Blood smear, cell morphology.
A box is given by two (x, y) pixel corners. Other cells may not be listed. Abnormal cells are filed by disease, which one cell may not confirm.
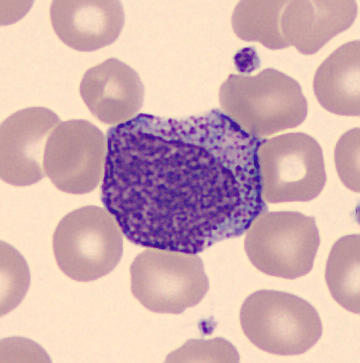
Promyelocyte: (100, 105)-(266, 255)